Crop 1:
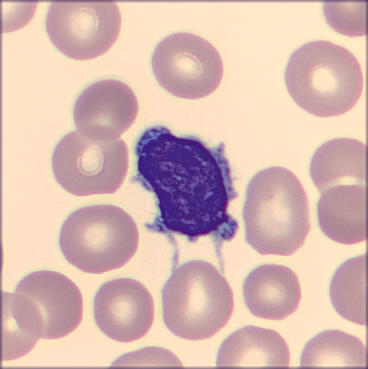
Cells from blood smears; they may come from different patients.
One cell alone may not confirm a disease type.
Lymphocyte.
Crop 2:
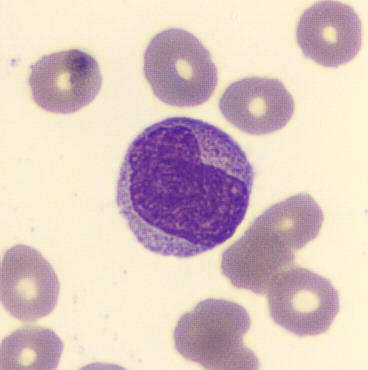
Acute promyelocytic leukemia (AML-M3) cell.
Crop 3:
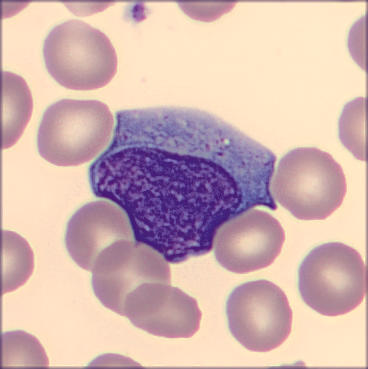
Hyperbasophilic/activated lymphocyte.
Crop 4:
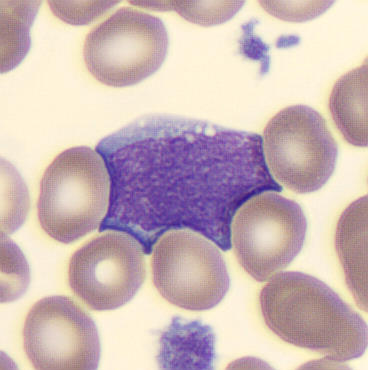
Myeloblast.
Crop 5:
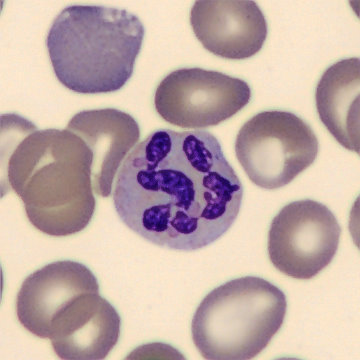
Neutrophil.
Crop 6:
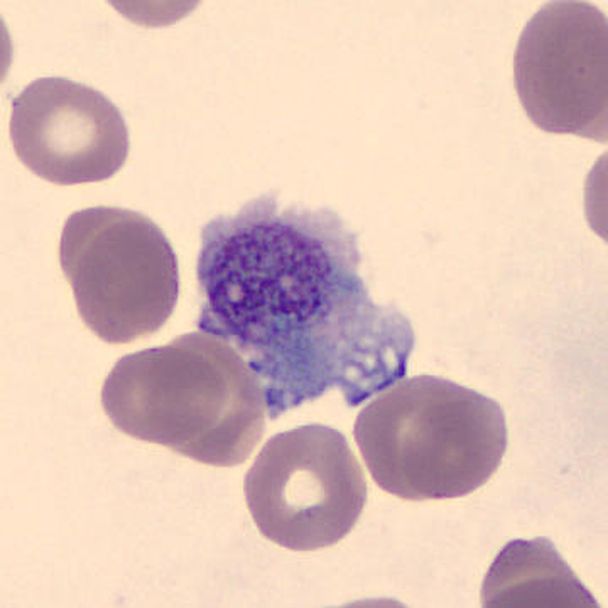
Giant platelet.